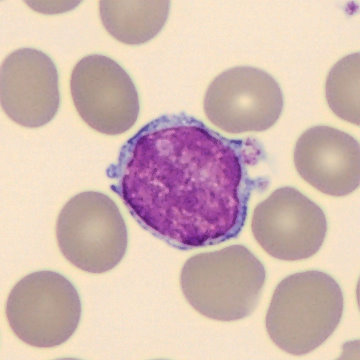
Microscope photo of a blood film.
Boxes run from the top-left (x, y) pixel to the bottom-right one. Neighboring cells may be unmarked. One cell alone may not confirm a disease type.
(104, 110) to (266, 253): chronic lymphocytic leukemia cell